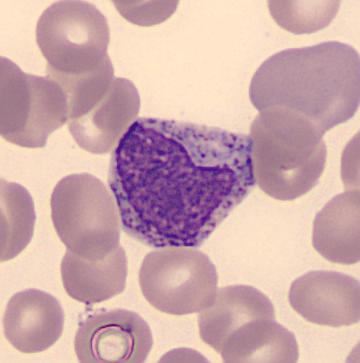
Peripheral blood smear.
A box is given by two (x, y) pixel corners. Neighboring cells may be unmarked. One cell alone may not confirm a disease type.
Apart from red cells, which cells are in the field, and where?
Myelocyte: (106, 115)-(254, 250)